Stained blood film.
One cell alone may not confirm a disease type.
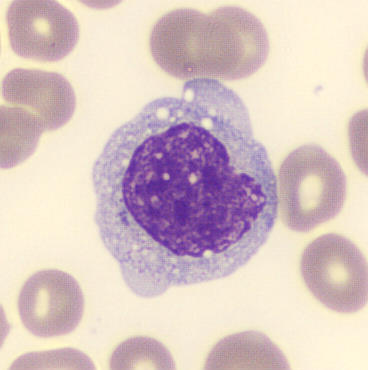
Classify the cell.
This is a monocyte.